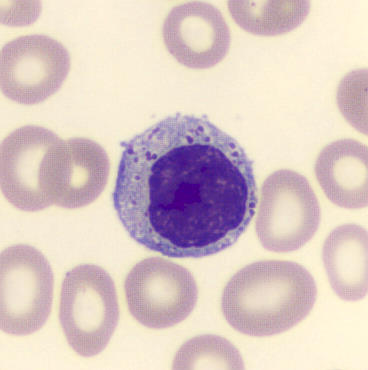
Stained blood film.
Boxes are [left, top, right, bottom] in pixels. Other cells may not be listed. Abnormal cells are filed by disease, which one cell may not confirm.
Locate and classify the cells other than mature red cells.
Large granular lymphocyte: [110, 111, 260, 261]